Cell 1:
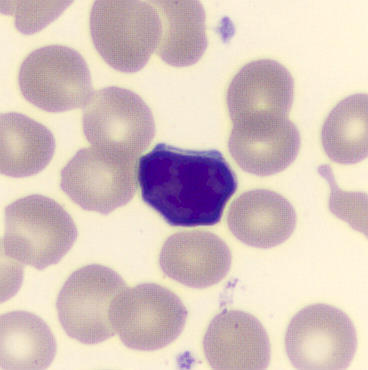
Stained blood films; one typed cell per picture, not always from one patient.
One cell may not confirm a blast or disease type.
Chronic lymphocytic leukemia cell.
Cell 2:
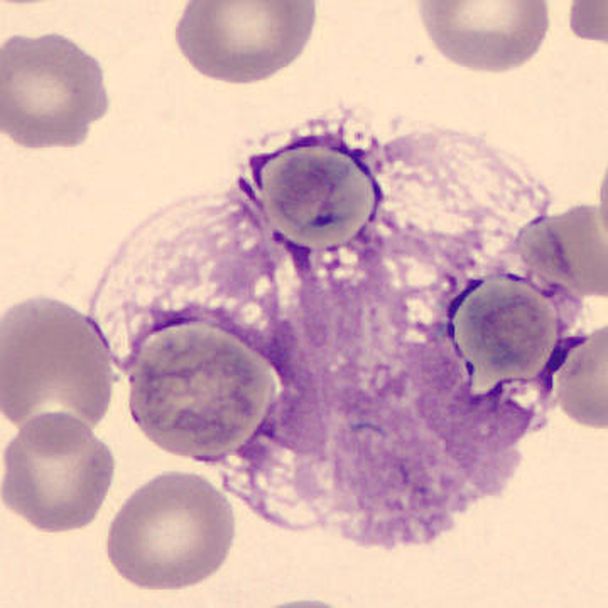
Lysed cell.
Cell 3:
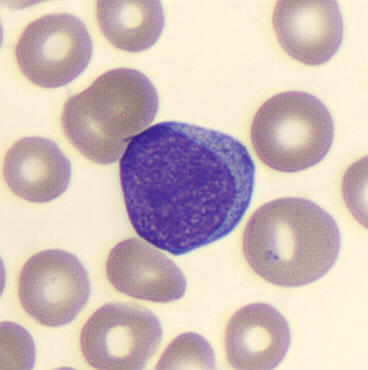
Myeloblast.
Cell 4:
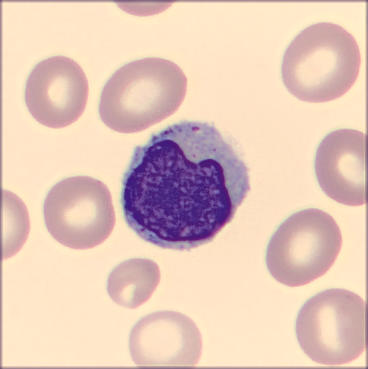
Large granular lymphocyte.
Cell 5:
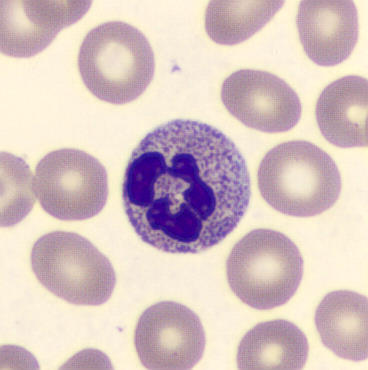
Neutrophil.
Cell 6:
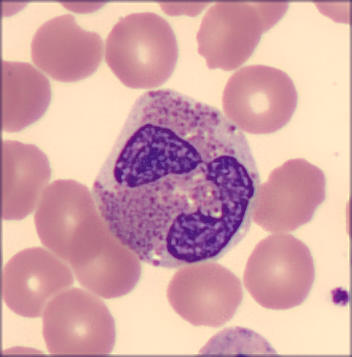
Eosinophil.
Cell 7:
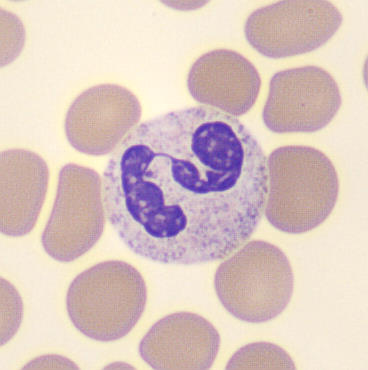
Neutrophil.
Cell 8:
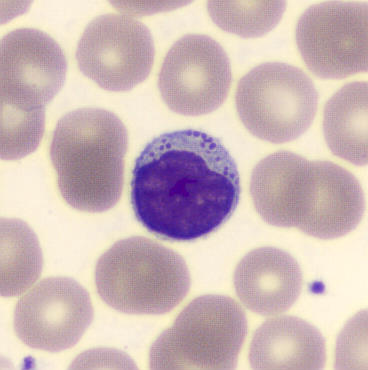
Large granular lymphocyte.